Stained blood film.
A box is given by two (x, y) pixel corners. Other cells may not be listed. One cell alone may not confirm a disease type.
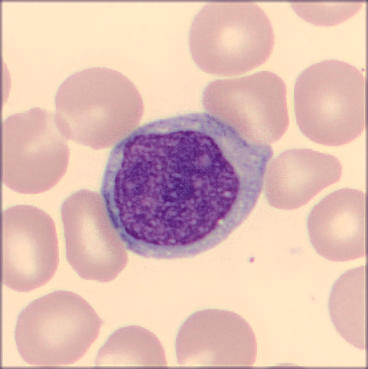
Hyperbasophilic/activated lymphocyte: (99, 111)-(265, 261)